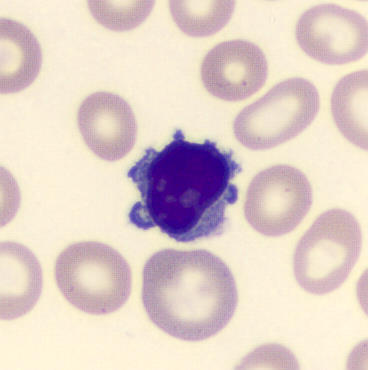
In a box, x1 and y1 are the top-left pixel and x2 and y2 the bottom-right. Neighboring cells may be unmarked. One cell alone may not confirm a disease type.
Stained blood film.
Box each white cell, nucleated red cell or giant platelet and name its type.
Lymphocyte: x1=126 y1=132 x2=241 y2=243